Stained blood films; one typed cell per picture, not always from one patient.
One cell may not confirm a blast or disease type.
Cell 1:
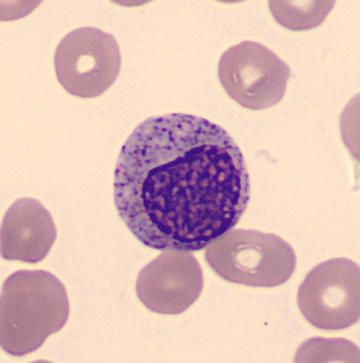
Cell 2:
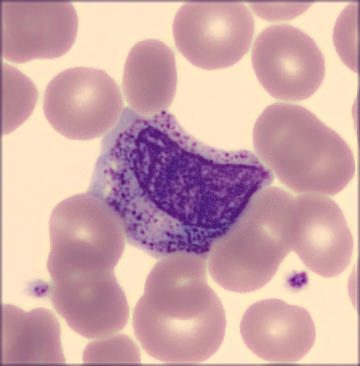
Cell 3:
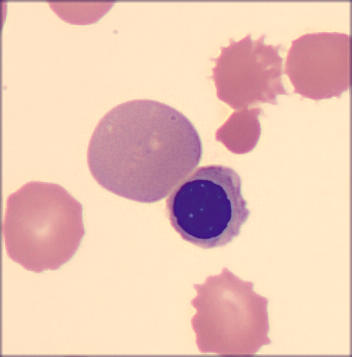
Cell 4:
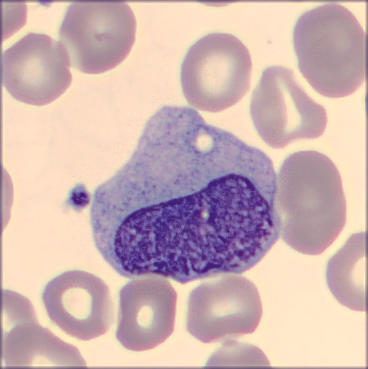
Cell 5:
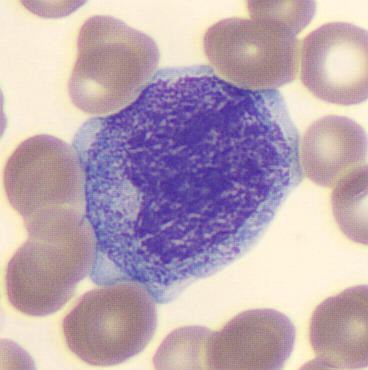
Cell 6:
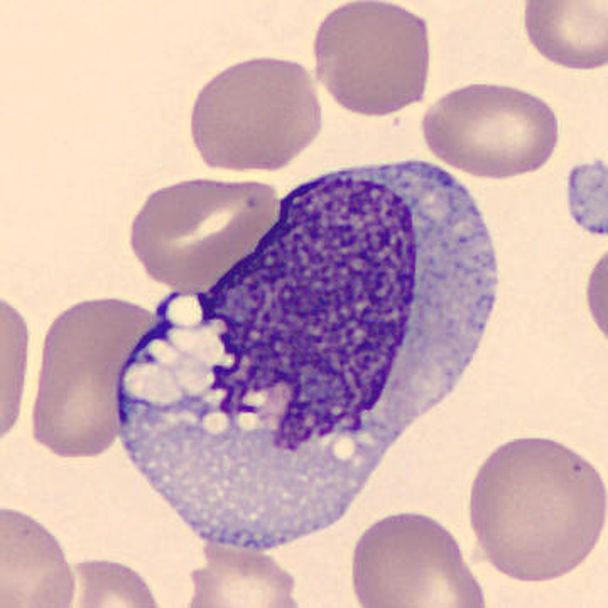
Cell 1: myelocyte
Cell 2: myelocyte
Cell 3: erythroblast
Cell 4: monocyte
Cell 5: promyelocyte
Cell 6: monoblast